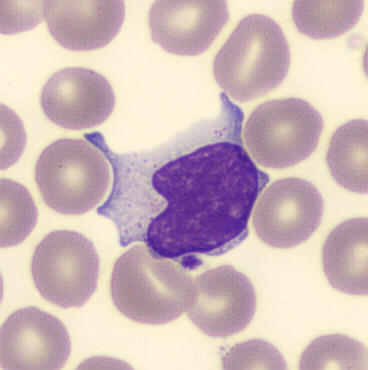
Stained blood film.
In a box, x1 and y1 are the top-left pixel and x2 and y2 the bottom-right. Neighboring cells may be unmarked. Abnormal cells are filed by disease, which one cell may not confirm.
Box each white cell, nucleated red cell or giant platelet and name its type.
Hyperbasophilic/activated lymphocyte: x1=100 y1=117 x2=263 y2=263